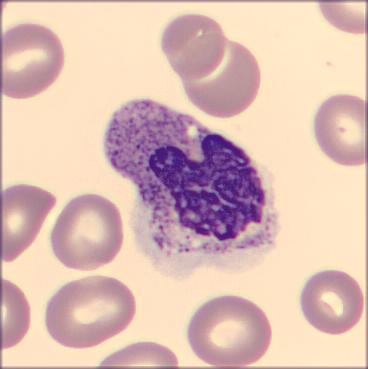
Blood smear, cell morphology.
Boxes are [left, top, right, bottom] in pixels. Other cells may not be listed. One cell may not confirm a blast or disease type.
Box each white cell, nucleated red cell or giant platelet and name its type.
Neutrophil: [100, 99, 280, 277]